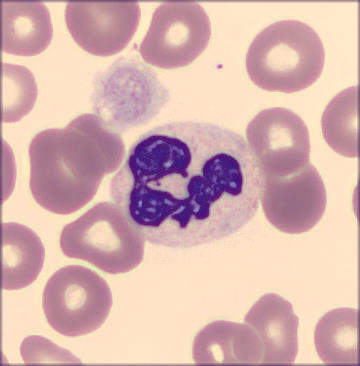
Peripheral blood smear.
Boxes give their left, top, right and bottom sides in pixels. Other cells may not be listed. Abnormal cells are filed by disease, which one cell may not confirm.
left=110, top=118, right=263, bottom=250: neutrophil